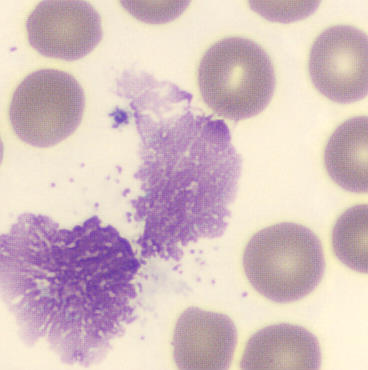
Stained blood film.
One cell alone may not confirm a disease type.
Classified as a lysed cell.